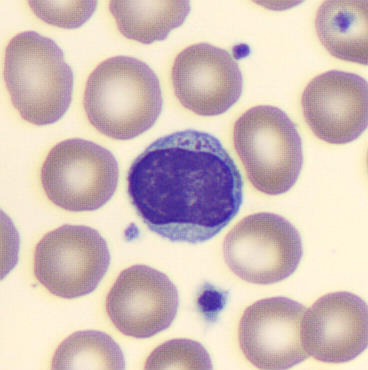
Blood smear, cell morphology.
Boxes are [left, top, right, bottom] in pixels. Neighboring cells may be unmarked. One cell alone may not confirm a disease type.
[125, 126, 245, 245]: large granular lymphocyte